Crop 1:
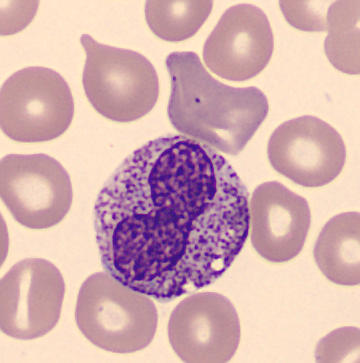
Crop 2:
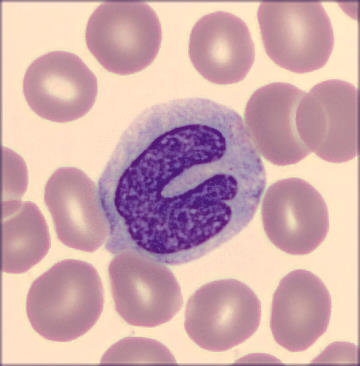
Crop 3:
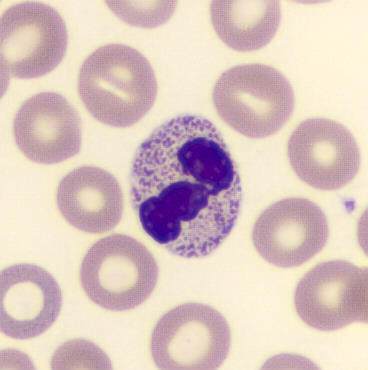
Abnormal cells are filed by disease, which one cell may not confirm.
Cells from blood smears; they may come from different patients.
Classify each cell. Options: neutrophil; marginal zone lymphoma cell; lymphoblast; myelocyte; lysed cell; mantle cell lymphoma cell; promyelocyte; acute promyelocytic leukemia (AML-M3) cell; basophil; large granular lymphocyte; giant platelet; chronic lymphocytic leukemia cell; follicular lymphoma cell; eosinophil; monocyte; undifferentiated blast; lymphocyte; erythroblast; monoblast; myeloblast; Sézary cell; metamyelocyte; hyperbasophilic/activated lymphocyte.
Crop 1: metamyelocyte
Crop 2: monocyte
Crop 3: neutrophil